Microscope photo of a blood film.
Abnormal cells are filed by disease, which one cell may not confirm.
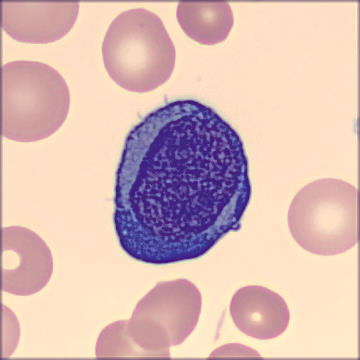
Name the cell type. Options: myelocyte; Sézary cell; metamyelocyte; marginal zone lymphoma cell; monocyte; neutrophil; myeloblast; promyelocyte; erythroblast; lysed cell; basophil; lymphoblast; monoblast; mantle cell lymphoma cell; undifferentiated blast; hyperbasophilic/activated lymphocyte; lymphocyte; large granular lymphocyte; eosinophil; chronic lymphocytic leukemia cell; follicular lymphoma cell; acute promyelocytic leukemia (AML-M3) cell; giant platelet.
Lymphoblast.